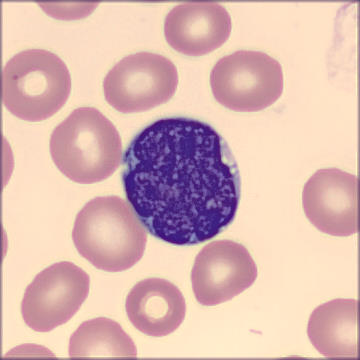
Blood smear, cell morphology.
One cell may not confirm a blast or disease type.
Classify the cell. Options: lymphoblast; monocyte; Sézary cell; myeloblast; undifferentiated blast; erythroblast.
Undifferentiated blast.